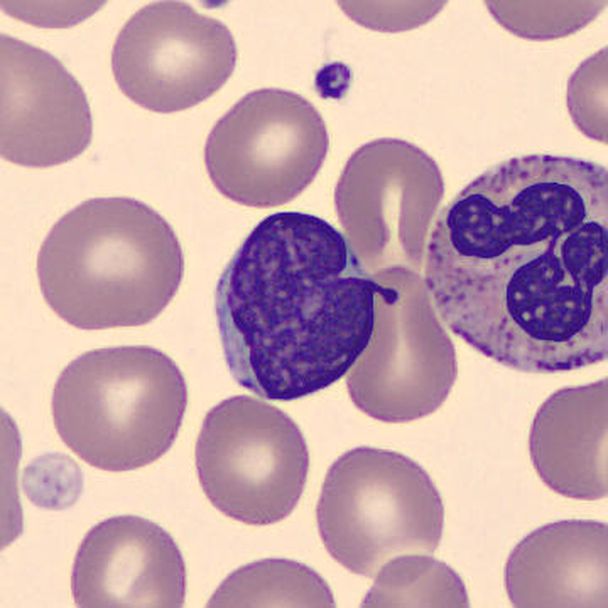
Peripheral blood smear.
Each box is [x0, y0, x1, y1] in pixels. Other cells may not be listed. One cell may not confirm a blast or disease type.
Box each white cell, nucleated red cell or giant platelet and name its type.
Chronic lymphocytic leukemia cell: [212, 209, 373, 403]
Neutrophil: [425, 147, 607, 375]